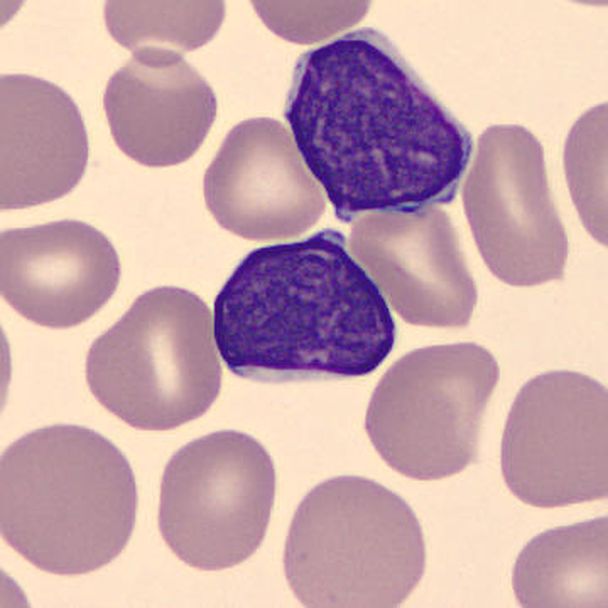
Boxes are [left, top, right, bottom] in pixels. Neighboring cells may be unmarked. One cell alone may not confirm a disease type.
Microscope photo of a blood film.
[210, 228, 397, 385]: chronic lymphocytic leukemia cell
[282, 24, 472, 225]: chronic lymphocytic leukemia cell